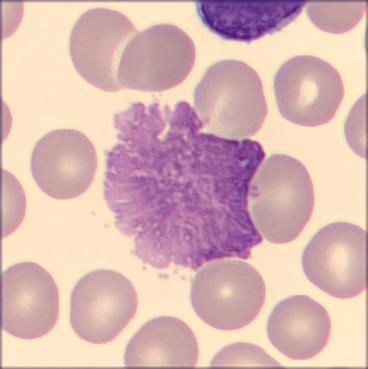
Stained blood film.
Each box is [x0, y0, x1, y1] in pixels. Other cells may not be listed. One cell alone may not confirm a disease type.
[100, 101, 265, 273]: lysed cell